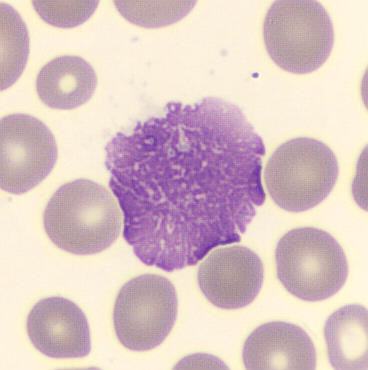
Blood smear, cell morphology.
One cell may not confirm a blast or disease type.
Classified as a lysed cell.